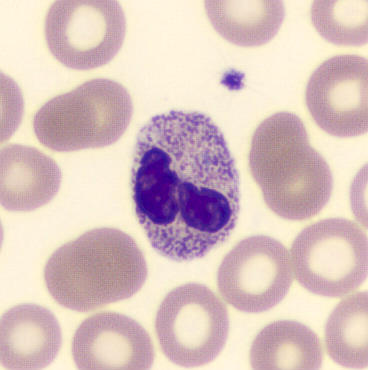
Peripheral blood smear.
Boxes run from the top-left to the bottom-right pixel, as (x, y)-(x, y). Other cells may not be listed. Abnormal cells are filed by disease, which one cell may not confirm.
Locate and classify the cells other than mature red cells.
Neutrophil: (128, 105)-(243, 260)